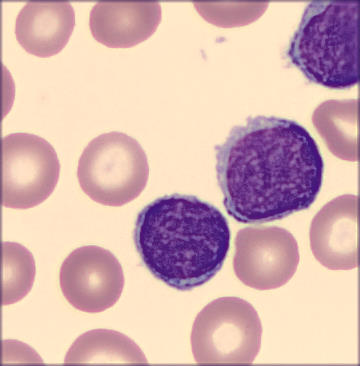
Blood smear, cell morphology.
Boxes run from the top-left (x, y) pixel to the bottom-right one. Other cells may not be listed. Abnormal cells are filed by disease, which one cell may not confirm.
3 cells are marked: chronic lymphocytic leukemia cell (3).
Chronic lymphocytic leukemia cell: (132, 191) to (230, 291)
Chronic lymphocytic leukemia cell: (214, 113) to (324, 224)
Chronic lymphocytic leukemia cell: (283, 0) to (358, 90)